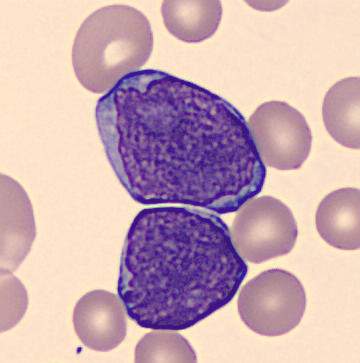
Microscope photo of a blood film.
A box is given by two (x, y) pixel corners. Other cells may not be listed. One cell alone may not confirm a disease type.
Lymphoblast: (92, 65)-(263, 217)
Lymphoblast: (115, 203)-(247, 330)